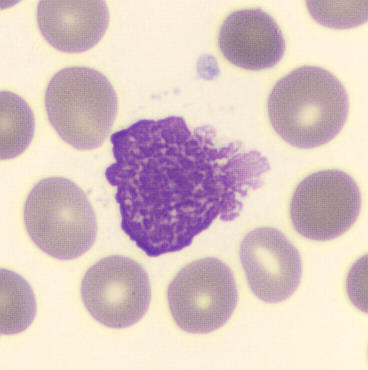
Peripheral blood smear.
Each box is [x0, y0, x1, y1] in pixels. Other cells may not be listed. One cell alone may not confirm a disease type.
Lysed cell: [103, 113, 268, 260]